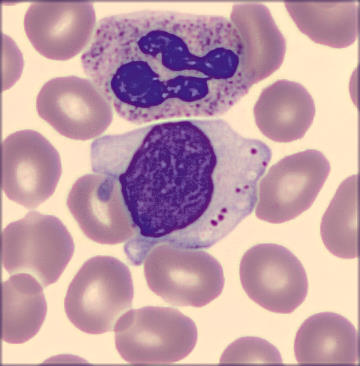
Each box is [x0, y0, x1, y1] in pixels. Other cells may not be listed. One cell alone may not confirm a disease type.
Stained blood film.
[116, 118, 267, 258]: large granular lymphocyte